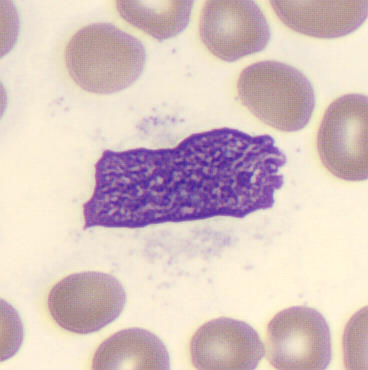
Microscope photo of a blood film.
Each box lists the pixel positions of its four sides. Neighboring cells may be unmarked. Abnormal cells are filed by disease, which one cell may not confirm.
Lysed cell: left=83, top=120, right=283, bottom=269